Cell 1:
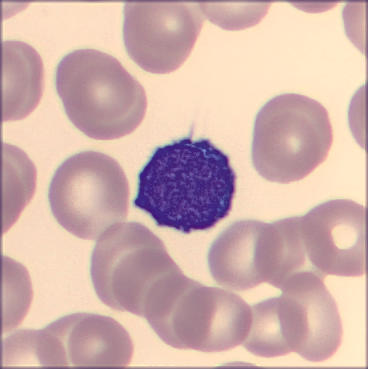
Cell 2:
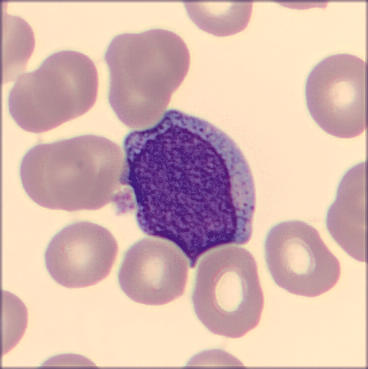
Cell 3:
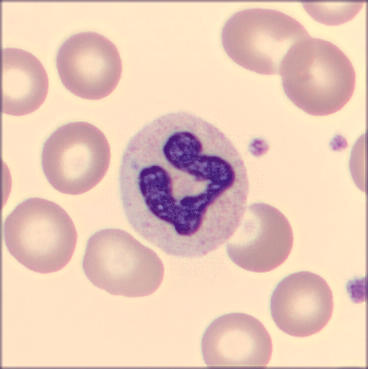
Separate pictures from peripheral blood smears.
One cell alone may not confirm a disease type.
Cell 1: lymphocyte
Cell 2: myeloblast
Cell 3: neutrophil